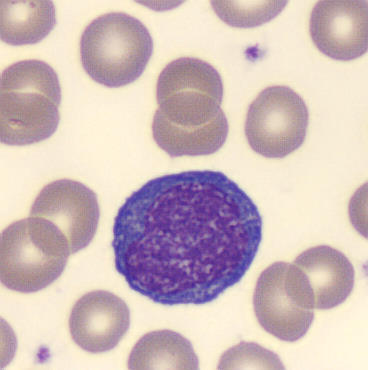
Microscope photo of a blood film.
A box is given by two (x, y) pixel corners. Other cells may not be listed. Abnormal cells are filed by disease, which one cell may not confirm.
(108, 165)-(267, 308): hyperbasophilic/activated lymphocyte